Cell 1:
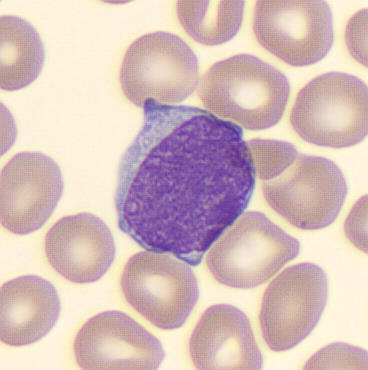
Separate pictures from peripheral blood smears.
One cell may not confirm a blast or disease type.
Mantle cell lymphoma cell.
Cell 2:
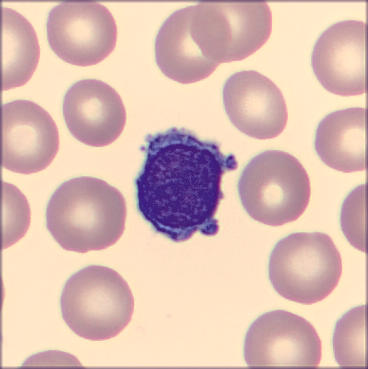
Lymphocyte.
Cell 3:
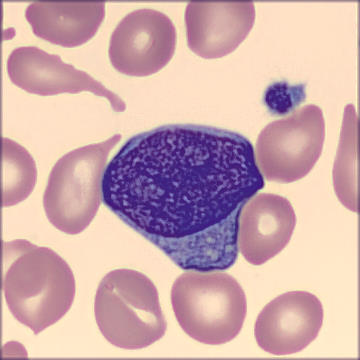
Undifferentiated blast.
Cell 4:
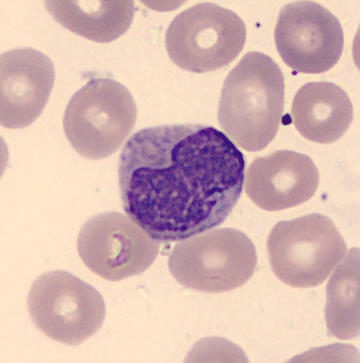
Metamyelocyte.
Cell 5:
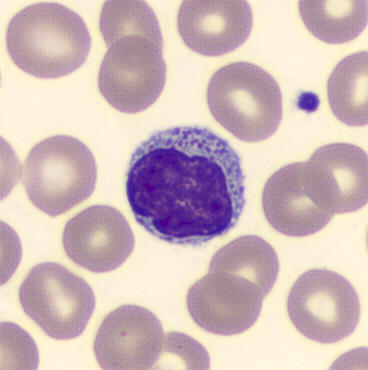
Large granular lymphocyte.
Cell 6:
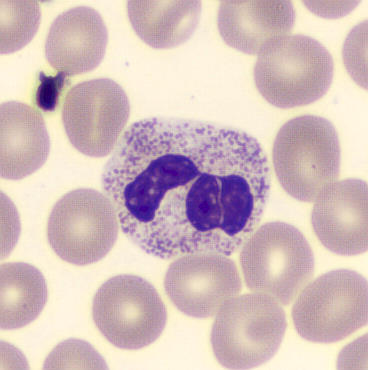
Neutrophil.